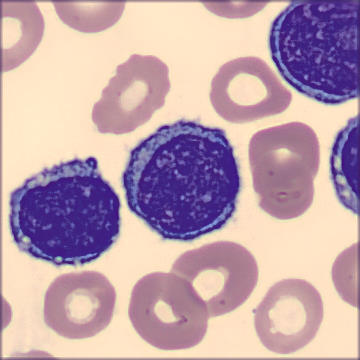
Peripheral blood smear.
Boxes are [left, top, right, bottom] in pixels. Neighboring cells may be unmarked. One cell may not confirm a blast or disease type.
[7, 155, 122, 269]: lymphocyte
[121, 117, 244, 243]: lymphocyte